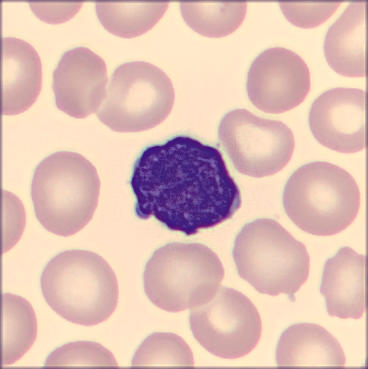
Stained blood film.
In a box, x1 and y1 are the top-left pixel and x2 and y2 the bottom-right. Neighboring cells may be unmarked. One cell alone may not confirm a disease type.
x1=128 y1=132 x2=241 y2=236: Sézary cell